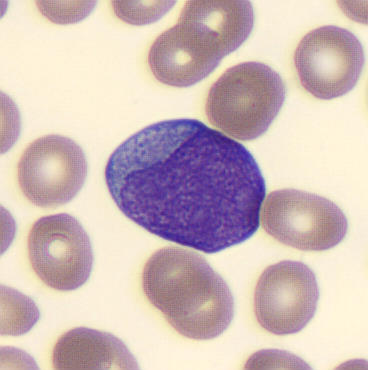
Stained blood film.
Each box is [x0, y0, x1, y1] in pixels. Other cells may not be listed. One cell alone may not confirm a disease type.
[101, 114, 272, 256]: myeloblast